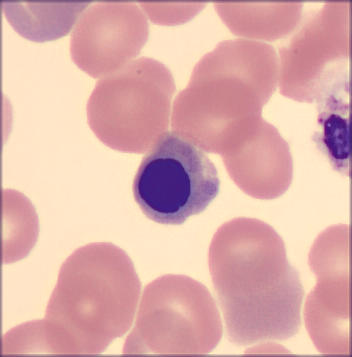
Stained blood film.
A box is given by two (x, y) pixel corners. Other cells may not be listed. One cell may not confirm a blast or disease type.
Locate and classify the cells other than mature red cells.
Erythroblast: (131, 134)-(219, 226)